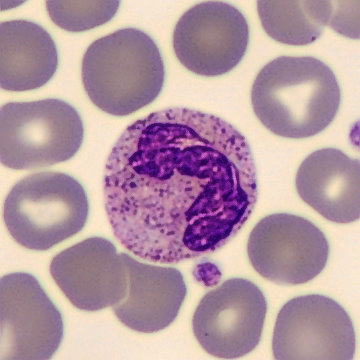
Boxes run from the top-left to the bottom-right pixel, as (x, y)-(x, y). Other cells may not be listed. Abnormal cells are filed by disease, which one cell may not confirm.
Blood smear, cell morphology.
Neutrophil: (100, 104)-(260, 263)